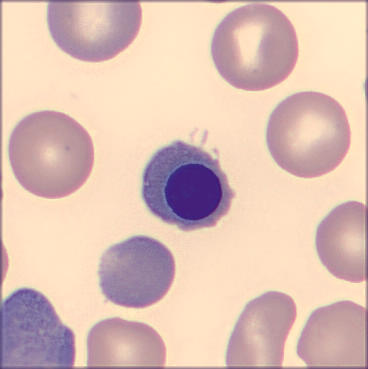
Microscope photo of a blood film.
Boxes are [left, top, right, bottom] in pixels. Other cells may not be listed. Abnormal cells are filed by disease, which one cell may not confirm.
Erythroblast: [139, 139, 234, 232]